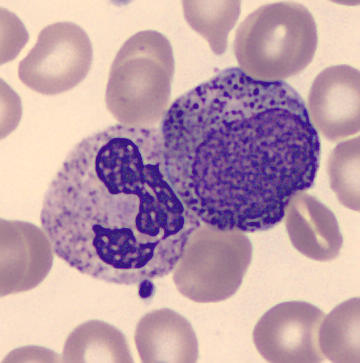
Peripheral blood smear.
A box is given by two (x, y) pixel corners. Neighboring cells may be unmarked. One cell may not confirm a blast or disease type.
(158, 66)-(320, 234): promyelocyte